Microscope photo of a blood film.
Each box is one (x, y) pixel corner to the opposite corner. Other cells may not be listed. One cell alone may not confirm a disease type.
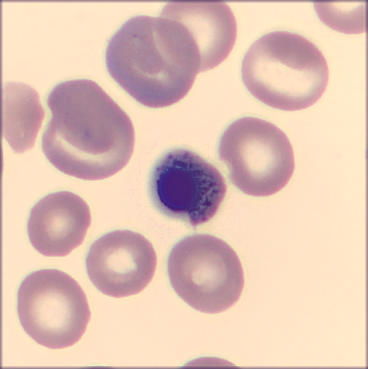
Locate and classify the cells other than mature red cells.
Erythroblast: (146, 147) to (227, 225)